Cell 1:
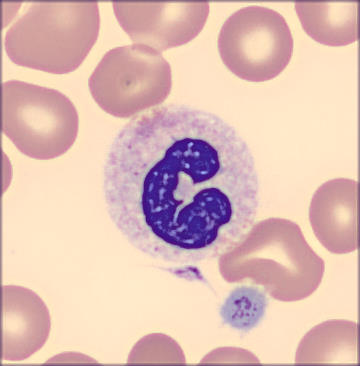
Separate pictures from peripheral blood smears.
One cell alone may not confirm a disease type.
Neutrophil.
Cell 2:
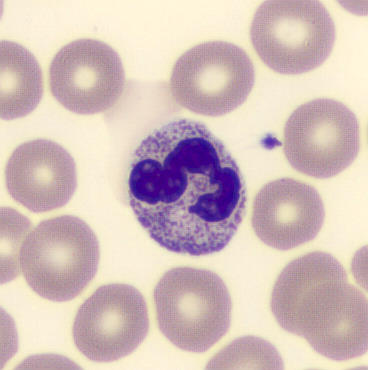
Neutrophil.
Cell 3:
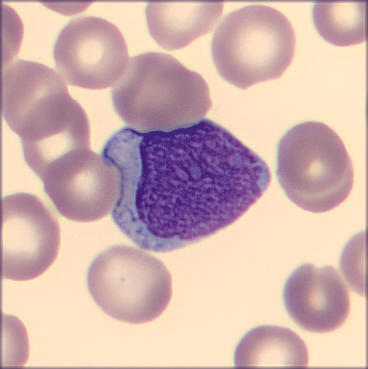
Myeloblast.
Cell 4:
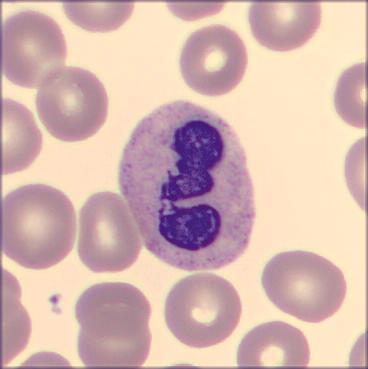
Neutrophil.